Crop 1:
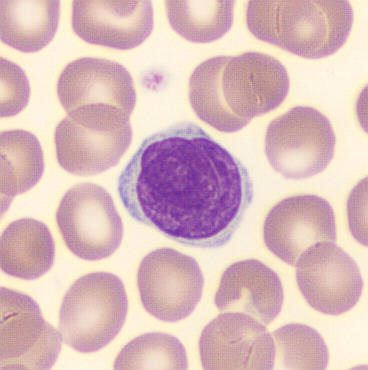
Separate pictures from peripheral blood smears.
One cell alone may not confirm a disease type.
Sézary cell.
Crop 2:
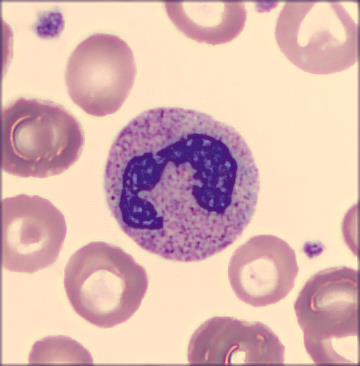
Neutrophil.
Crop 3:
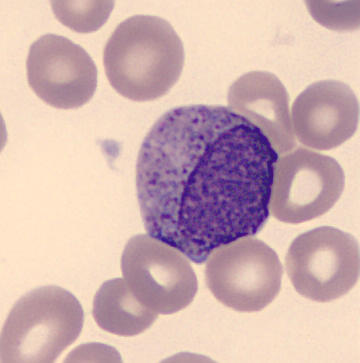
Myelocyte.